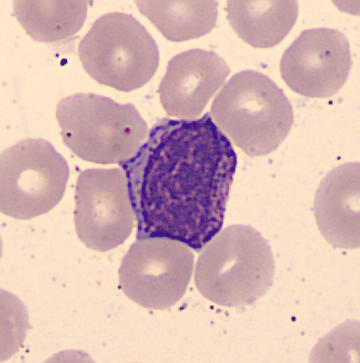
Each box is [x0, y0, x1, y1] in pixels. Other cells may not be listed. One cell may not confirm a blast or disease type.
Microscope photo of a blood film.
Myelocyte: [122, 115, 238, 252]